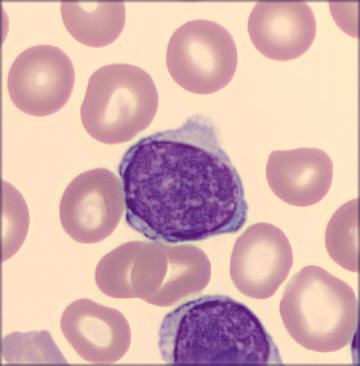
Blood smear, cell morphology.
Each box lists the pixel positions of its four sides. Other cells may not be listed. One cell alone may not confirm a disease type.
Chronic lymphocytic leukemia cell: left=118, top=116, right=247, bottom=244
Chronic lymphocytic leukemia cell: left=157, top=294, right=283, bottom=365